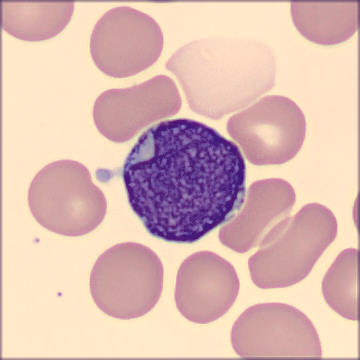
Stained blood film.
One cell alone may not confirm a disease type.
This is an undifferentiated blast.